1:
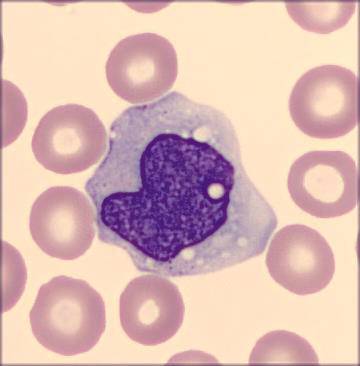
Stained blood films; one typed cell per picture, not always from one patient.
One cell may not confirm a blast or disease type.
Monocyte.
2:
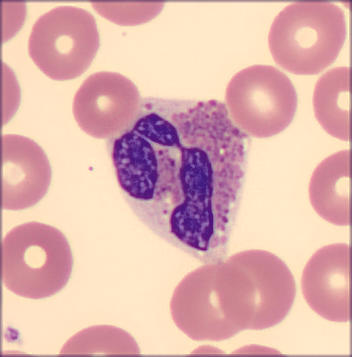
Eosinophil.
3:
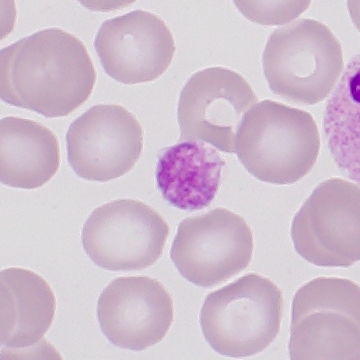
Giant platelet.